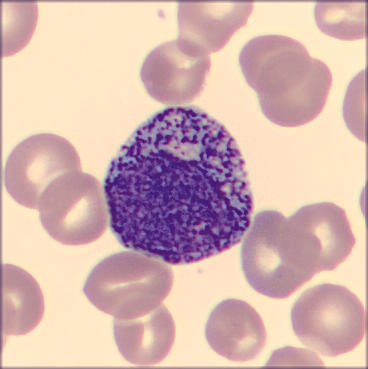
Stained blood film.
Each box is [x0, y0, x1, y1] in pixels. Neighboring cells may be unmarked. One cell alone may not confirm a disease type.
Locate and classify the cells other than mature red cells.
Myelocyte: [100, 103, 254, 268]